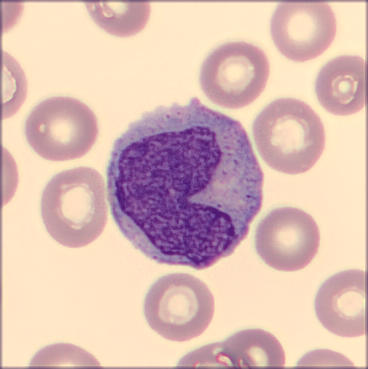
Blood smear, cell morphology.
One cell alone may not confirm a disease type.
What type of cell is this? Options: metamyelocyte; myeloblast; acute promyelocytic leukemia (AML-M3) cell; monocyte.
This is a monocyte.